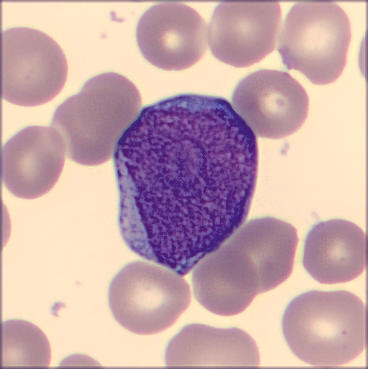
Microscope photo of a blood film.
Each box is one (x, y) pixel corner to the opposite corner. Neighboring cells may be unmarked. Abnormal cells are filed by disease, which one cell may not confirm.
(112, 91) to (259, 274): myeloblast